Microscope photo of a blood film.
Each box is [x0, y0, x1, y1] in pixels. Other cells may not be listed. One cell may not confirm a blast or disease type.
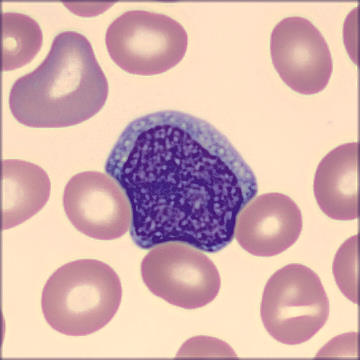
Undifferentiated blast: [104, 108, 258, 256]